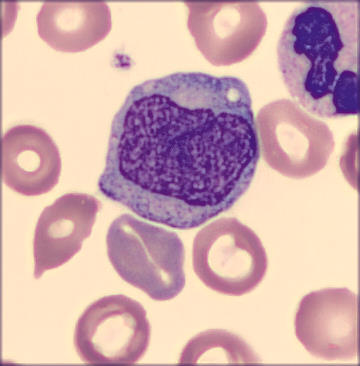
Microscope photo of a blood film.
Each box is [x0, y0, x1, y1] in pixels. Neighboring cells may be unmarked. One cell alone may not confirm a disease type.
Monocyte: [97, 69, 260, 229]